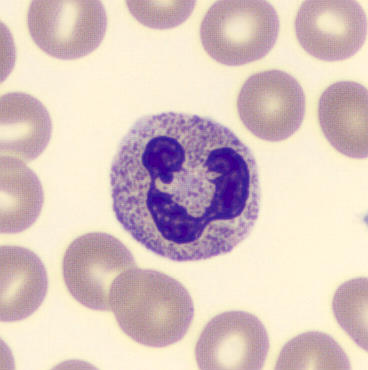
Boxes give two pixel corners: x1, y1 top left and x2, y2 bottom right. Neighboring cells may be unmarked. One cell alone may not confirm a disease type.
Microscope photo of a blood film.
Neutrophil: x1=108 y1=108 x2=263 y2=264